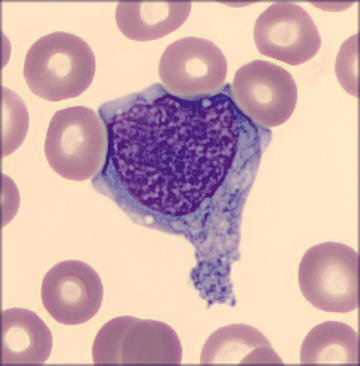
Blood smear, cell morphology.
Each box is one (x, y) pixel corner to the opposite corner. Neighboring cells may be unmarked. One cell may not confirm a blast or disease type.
Hyperbasophilic/activated lymphocyte: (93, 80) to (269, 307)